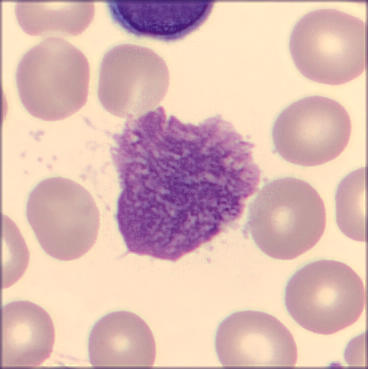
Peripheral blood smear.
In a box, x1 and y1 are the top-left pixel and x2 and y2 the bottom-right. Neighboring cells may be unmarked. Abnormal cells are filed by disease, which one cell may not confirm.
x1=111 y1=105 x2=259 y2=260: lysed cell